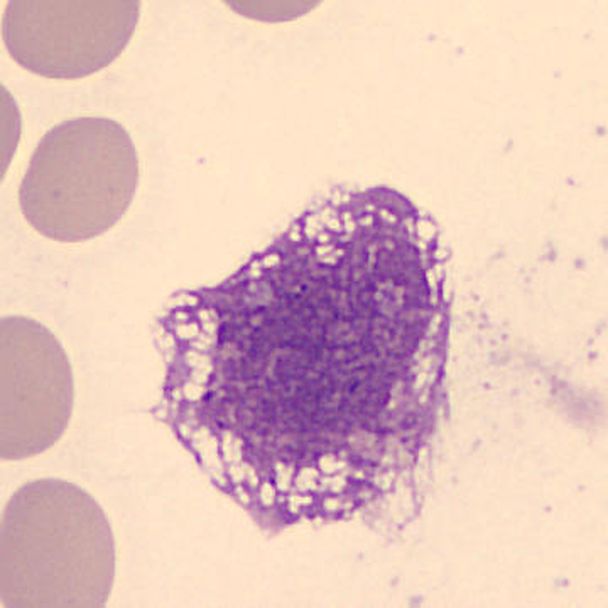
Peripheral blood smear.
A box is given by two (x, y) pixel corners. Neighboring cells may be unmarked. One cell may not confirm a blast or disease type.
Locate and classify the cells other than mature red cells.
Lysed cell: (152, 167)-(451, 548)